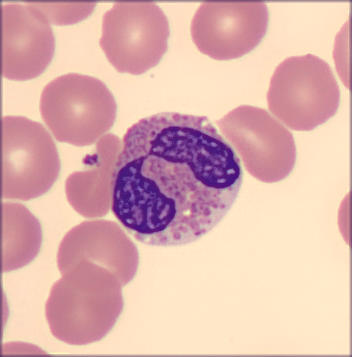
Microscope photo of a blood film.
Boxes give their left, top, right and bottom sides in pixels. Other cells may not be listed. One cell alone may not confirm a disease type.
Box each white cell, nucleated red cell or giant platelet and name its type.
Eosinophil: left=109, top=110, right=244, bottom=249